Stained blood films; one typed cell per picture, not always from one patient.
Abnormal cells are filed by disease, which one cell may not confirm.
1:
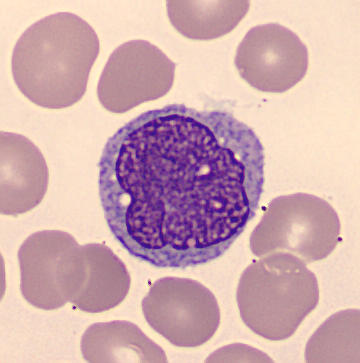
Monoblast.
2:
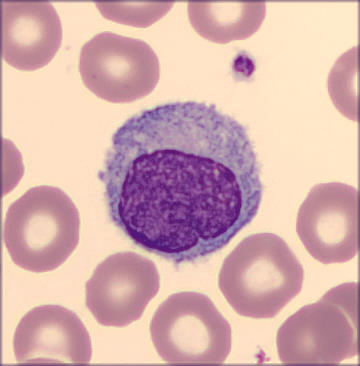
Monocyte.
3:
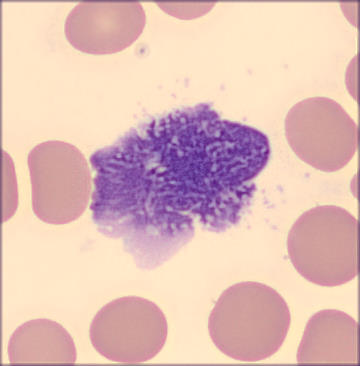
Lysed cell.
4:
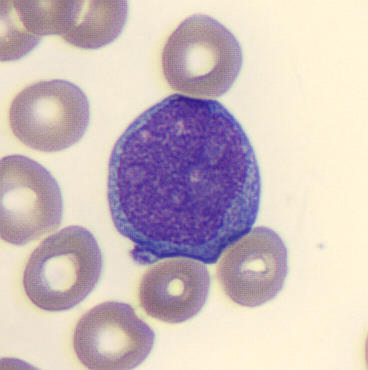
Myeloblast.
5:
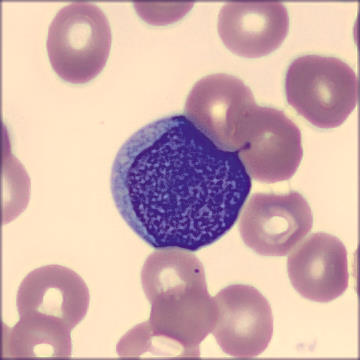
Undifferentiated blast.
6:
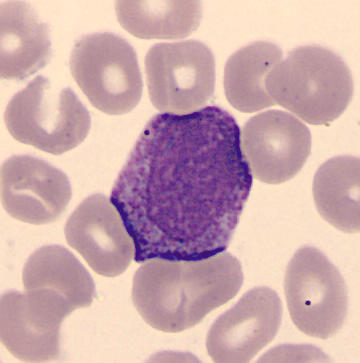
Monocyte.